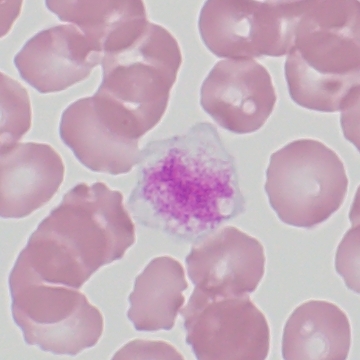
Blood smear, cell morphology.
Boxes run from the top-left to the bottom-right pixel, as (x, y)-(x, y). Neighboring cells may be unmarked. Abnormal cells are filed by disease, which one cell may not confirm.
Giant platelet: (130, 121)-(246, 247)